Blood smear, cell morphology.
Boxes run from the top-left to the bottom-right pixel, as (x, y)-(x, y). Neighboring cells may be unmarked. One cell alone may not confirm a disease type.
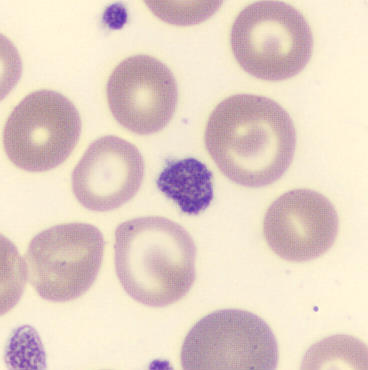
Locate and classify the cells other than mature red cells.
Giant platelet: (151, 142)-(219, 226)